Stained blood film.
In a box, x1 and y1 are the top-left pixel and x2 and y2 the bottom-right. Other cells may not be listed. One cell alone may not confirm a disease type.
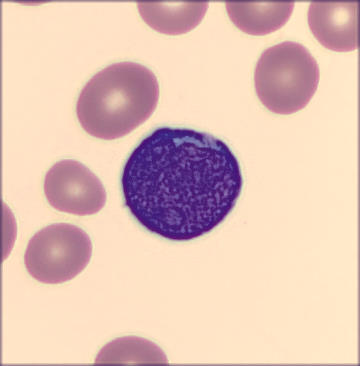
Lymphoblast: x1=119 y1=123 x2=244 y2=241